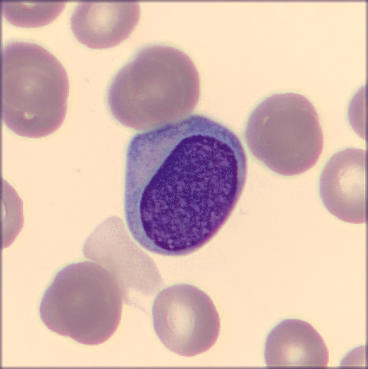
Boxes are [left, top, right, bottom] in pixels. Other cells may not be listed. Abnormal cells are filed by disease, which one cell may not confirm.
Peripheral blood smear.
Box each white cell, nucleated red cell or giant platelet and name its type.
Undifferentiated blast: [121, 115, 248, 257]